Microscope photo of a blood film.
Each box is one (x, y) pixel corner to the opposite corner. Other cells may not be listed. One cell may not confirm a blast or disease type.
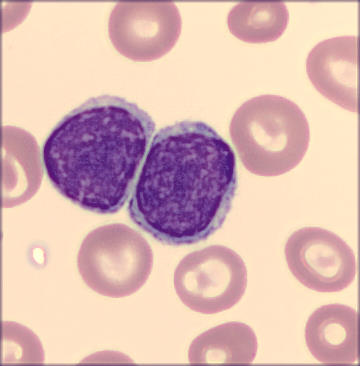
(41, 93) to (152, 214): chronic lymphocytic leukemia cell
(128, 118) to (238, 247): chronic lymphocytic leukemia cell